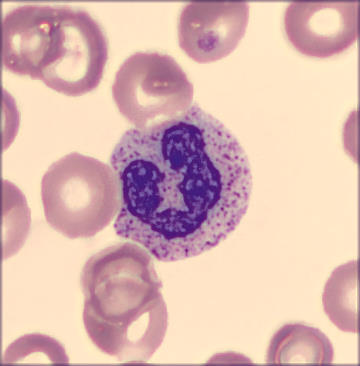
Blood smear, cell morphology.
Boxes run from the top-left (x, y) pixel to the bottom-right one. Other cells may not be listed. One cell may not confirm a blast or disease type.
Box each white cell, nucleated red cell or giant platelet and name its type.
Neutrophil: (108, 106) to (253, 263)